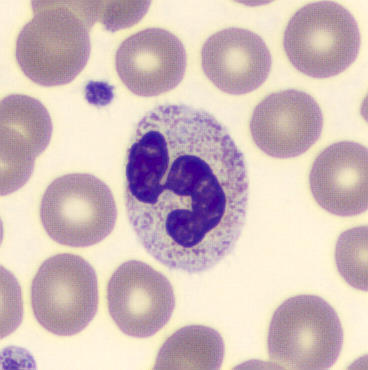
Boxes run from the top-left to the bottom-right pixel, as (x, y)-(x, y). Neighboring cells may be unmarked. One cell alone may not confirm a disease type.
Stained blood film.
Neutrophil: (122, 101)-(252, 275)